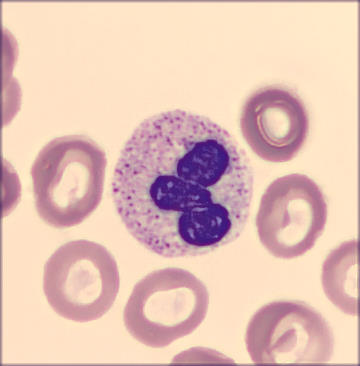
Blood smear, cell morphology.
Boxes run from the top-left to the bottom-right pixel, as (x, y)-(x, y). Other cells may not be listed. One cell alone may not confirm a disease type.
Neutrophil: (110, 108)-(253, 260)